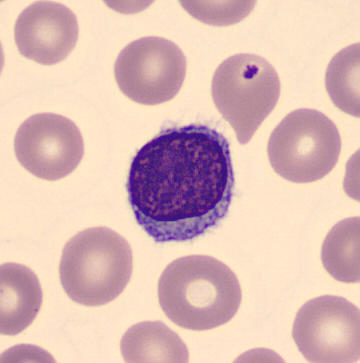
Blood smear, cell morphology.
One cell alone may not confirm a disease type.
This is a chronic lymphocytic leukemia cell.